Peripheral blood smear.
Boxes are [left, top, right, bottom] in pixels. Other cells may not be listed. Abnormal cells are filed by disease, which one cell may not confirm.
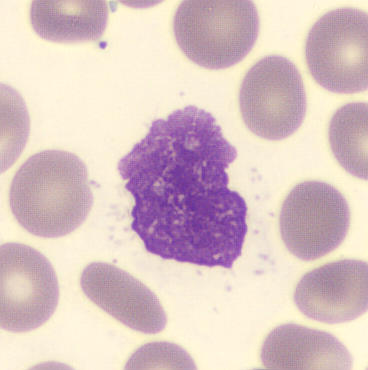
Lysed cell: [116, 106, 249, 270]